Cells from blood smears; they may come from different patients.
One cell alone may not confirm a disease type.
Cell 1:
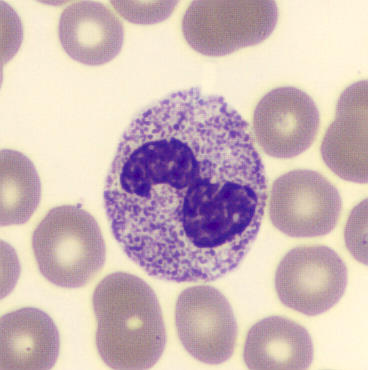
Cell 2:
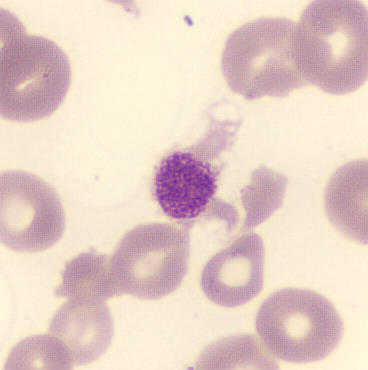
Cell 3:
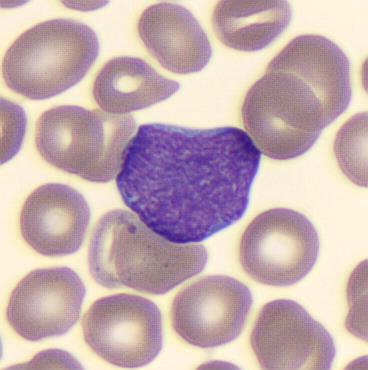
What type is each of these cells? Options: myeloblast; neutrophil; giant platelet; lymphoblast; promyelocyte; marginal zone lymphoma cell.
Cell 1: neutrophil
Cell 2: giant platelet
Cell 3: myeloblast